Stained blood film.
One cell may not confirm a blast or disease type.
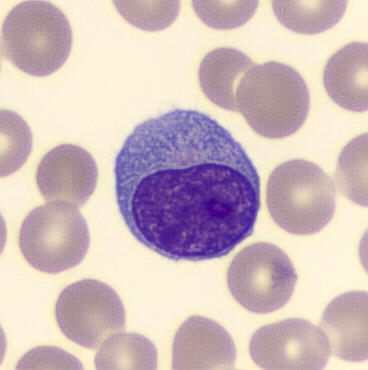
Hyperbasophilic/activated lymphocyte.